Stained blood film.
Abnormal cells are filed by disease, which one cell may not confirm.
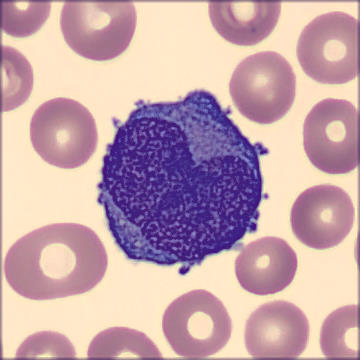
Acute promyelocytic leukemia (AML-M3) cell.